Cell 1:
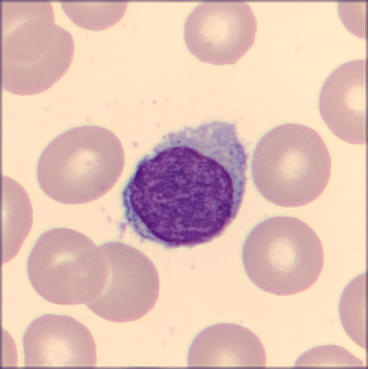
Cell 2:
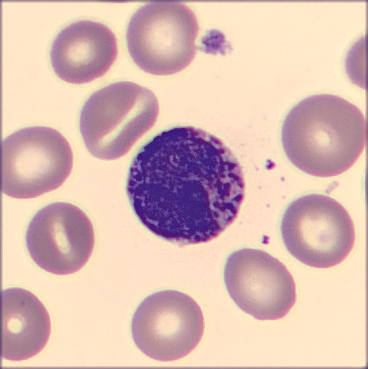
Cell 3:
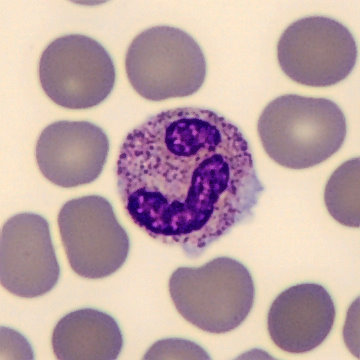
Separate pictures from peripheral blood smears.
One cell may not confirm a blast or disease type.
Cell 1: lymphocyte
Cell 2: basophil
Cell 3: neutrophil